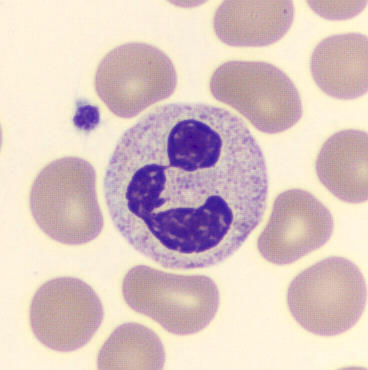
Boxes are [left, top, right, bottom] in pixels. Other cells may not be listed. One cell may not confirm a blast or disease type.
Stained blood film.
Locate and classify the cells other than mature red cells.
Neutrophil: [101, 99, 270, 273]